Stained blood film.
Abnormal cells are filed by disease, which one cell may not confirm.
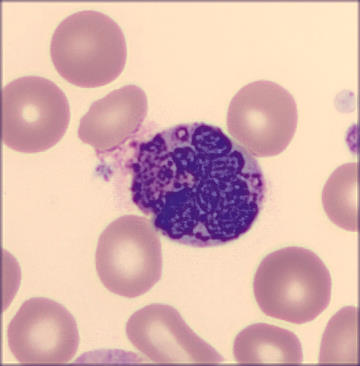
The cell is a basophil.